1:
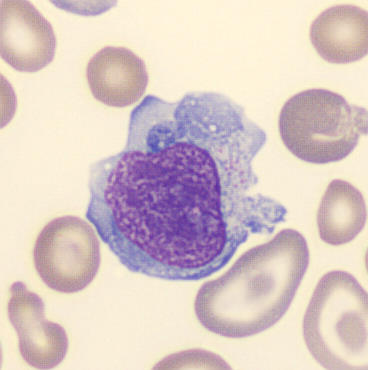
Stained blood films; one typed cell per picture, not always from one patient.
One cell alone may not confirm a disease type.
Hyperbasophilic/activated lymphocyte.
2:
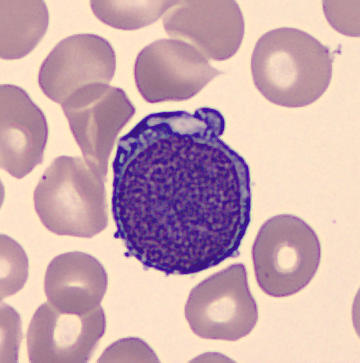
Myeloblast.
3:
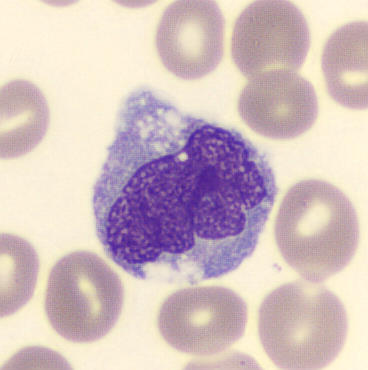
Monocyte.
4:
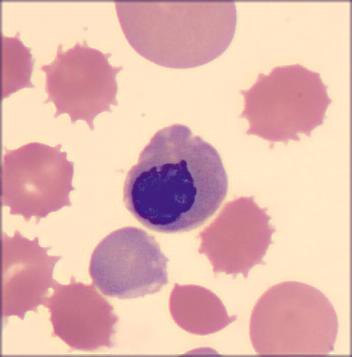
Erythroblast.
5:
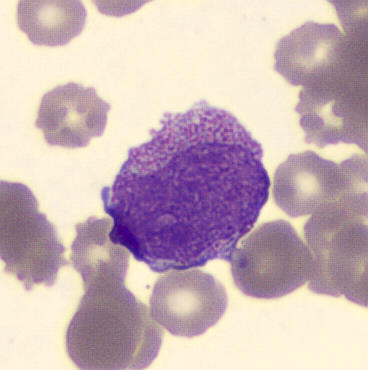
Acute promyelocytic leukemia (AML-M3) cell.
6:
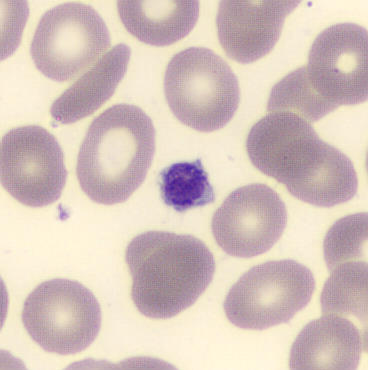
Giant platelet.
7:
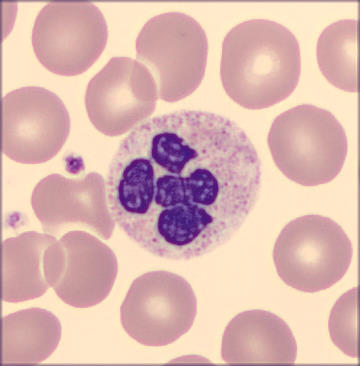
Neutrophil.
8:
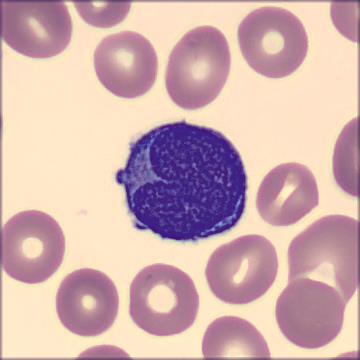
Acute promyelocytic leukemia (AML-M3) cell.